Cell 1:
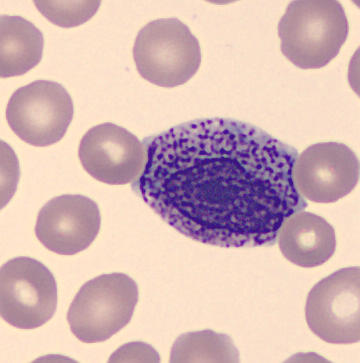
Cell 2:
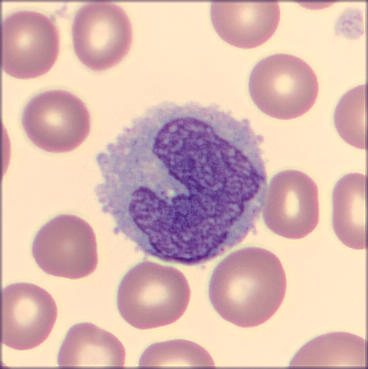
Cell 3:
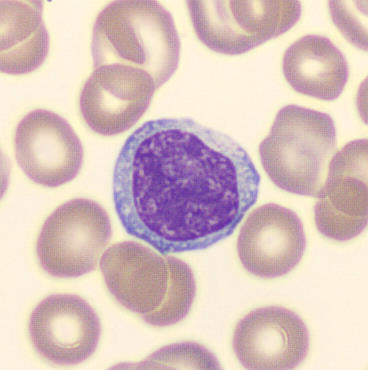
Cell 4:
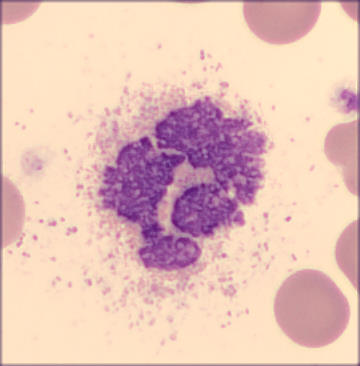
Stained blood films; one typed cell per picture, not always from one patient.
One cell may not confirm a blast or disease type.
Cell 1: myelocyte
Cell 2: monocyte
Cell 3: hyperbasophilic/activated lymphocyte
Cell 4: lysed cell